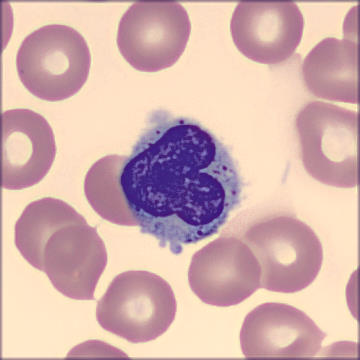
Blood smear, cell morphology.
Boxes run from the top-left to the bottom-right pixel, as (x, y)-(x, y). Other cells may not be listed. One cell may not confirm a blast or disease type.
Large granular lymphocyte: (119, 111)-(243, 252)